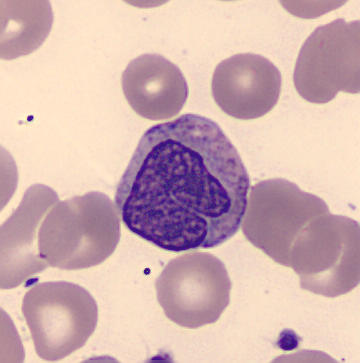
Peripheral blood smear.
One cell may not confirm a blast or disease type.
This is a metamyelocyte.